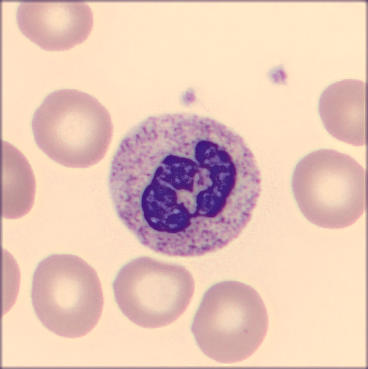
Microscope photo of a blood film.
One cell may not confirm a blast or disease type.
Neutrophil.